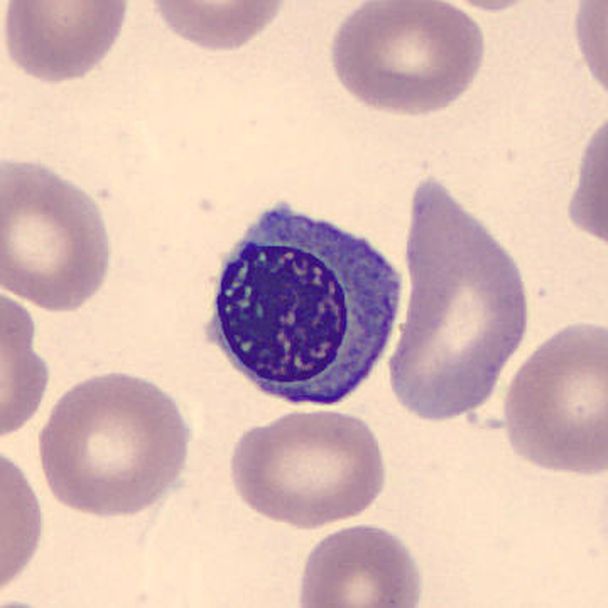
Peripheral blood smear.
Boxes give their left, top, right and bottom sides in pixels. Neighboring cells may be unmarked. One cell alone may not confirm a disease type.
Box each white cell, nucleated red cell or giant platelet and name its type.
Erythroblast: left=210, top=203, right=402, bottom=407